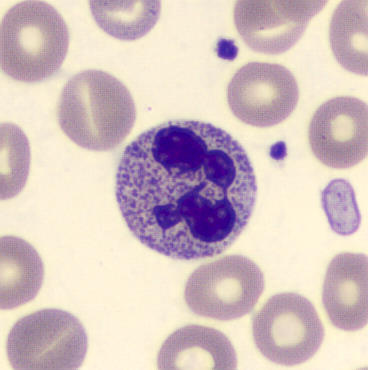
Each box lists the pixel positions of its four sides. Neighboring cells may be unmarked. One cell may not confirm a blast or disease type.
Stained blood film.
Neutrophil: left=112, top=117, right=260, bottom=264